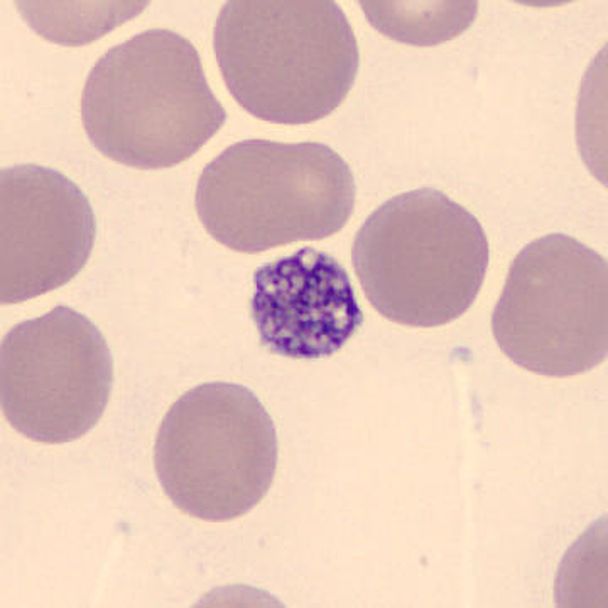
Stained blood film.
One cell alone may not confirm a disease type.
The cell is a giant platelet.